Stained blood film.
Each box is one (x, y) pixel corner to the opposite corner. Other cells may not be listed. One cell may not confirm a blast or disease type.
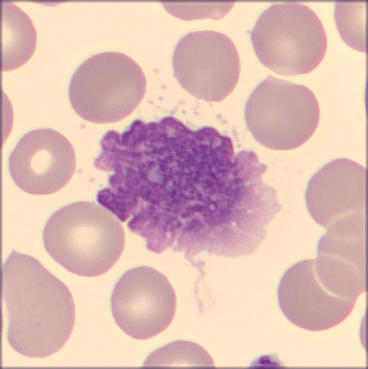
(92, 114) to (270, 259): lysed cell